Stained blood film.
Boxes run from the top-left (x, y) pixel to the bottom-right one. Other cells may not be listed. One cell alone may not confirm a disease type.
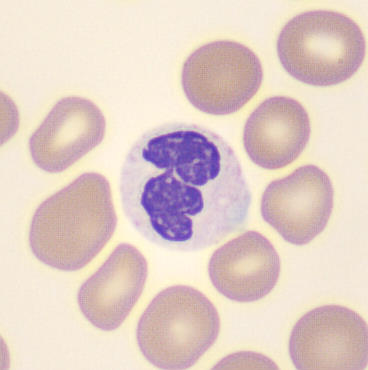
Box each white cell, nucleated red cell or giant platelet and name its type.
Neutrophil: (116, 120) to (253, 254)